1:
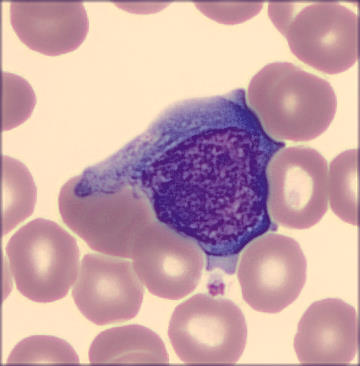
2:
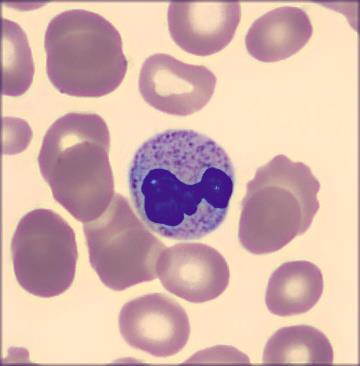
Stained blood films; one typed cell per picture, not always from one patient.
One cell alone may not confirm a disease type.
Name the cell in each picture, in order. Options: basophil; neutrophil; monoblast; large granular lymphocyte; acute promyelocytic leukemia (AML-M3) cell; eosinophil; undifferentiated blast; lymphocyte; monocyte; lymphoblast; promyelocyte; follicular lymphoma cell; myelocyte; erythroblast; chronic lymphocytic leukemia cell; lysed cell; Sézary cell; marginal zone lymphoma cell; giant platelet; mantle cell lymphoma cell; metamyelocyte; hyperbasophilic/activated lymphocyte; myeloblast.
1: hyperbasophilic/activated lymphocyte
2: neutrophil